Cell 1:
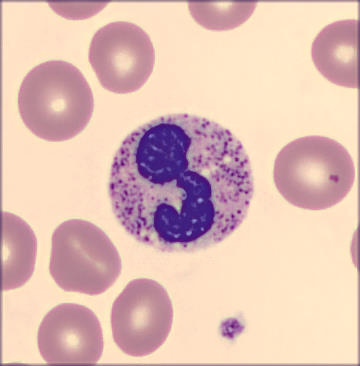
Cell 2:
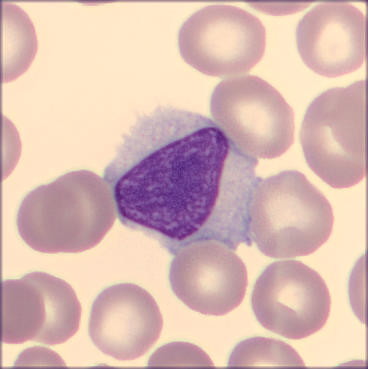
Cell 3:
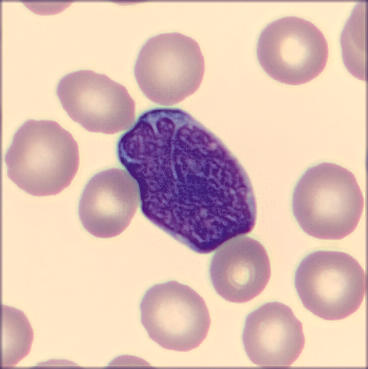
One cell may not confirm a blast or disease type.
Cells from blood smears; they may come from different patients.
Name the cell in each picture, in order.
Cell 1: neutrophil
Cell 2: hyperbasophilic/activated lymphocyte
Cell 3: lymphoblast